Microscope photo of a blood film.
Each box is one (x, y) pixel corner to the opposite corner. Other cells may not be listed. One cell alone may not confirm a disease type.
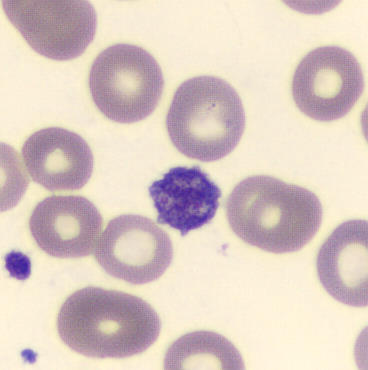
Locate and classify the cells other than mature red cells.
Giant platelet: (147, 164) to (221, 232)